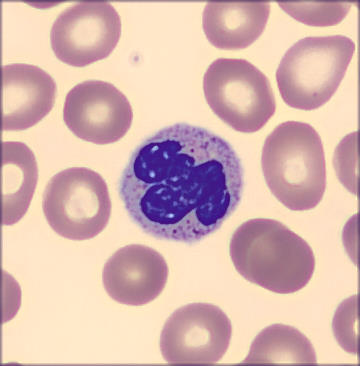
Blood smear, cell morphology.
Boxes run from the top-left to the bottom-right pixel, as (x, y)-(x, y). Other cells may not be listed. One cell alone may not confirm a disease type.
Neutrophil: (118, 121)-(245, 245)